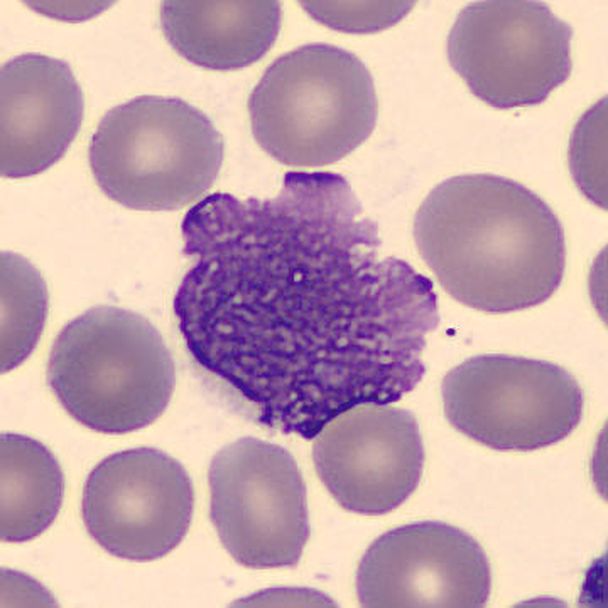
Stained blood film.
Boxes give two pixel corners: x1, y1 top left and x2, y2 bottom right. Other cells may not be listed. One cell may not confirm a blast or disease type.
Lysed cell: x1=170 y1=172 x2=439 y2=441